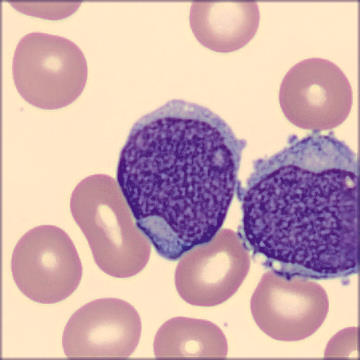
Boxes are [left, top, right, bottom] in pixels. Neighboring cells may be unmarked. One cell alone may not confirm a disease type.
Blood smear, cell morphology.
Undifferentiated blast: [115, 96, 244, 261]
Undifferentiated blast: [239, 132, 359, 282]